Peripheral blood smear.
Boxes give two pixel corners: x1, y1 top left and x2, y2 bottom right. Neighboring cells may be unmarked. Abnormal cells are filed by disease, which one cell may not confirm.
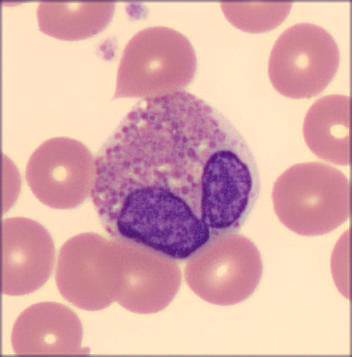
x1=90 y1=89 x2=259 y2=262: eosinophil